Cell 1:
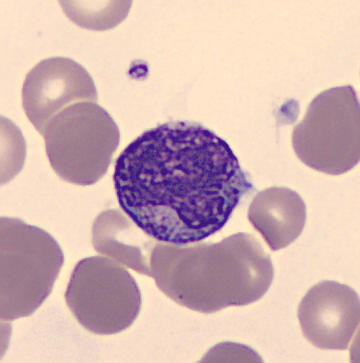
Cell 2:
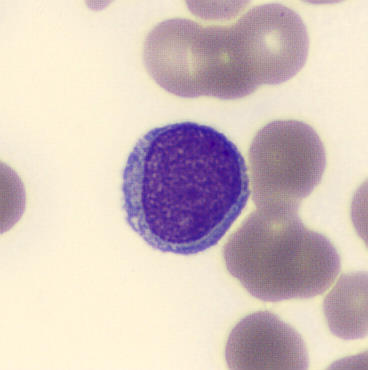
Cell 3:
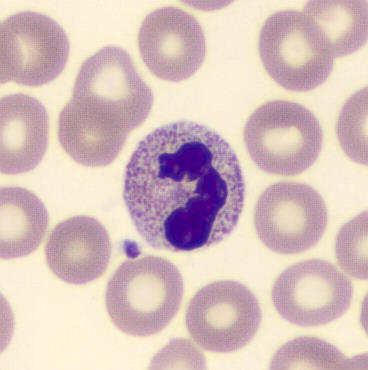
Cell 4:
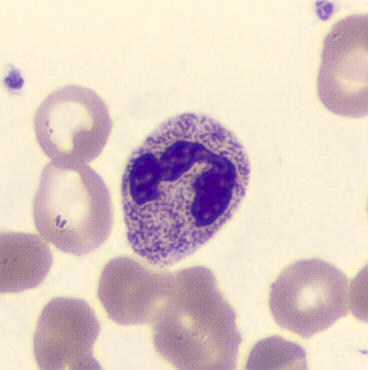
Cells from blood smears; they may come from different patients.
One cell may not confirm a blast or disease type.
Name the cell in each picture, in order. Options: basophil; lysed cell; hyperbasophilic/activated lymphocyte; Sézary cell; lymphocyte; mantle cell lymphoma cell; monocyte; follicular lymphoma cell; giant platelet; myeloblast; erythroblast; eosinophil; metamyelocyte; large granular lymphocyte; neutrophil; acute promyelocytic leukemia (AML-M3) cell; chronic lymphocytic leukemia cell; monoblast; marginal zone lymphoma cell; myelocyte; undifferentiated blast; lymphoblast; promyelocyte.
Cell 1: myelocyte
Cell 2: undifferentiated blast
Cell 3: neutrophil
Cell 4: neutrophil